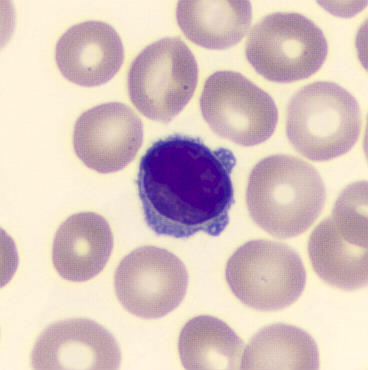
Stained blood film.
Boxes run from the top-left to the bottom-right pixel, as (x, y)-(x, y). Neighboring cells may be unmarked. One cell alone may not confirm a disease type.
Marginal zone lymphoma cell: (134, 131)-(237, 240)